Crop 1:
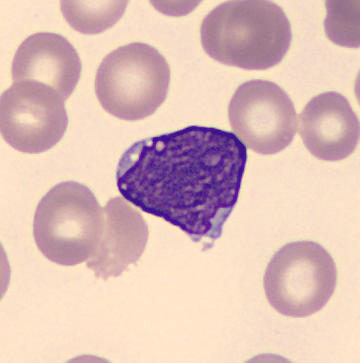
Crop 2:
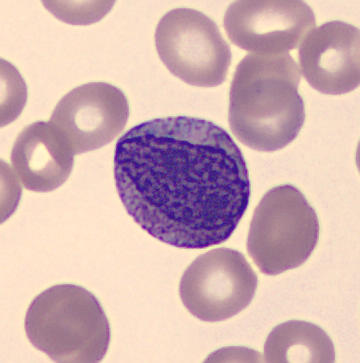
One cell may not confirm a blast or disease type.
Cells from blood smears; they may come from different patients.
Crop 1: lymphoblast
Crop 2: myelocyte